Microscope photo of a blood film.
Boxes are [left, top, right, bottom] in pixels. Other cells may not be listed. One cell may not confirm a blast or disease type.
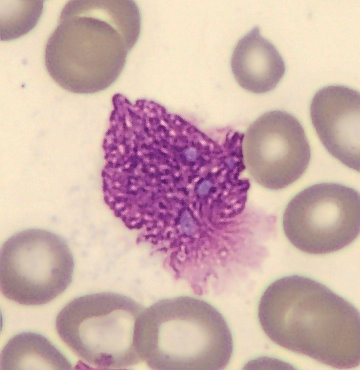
Lysed cell: [93, 90, 266, 300]